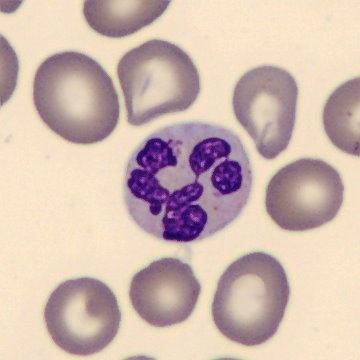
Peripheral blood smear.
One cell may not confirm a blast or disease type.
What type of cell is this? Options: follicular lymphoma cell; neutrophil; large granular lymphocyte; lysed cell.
This is a neutrophil.